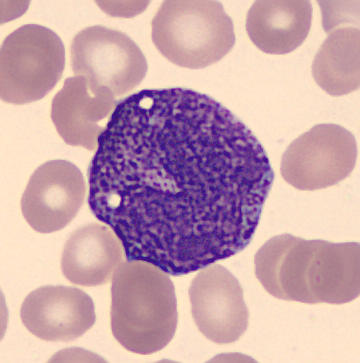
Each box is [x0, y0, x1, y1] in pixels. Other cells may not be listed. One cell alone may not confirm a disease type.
Stained blood film.
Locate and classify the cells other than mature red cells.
Promyelocyte: [85, 83, 271, 278]